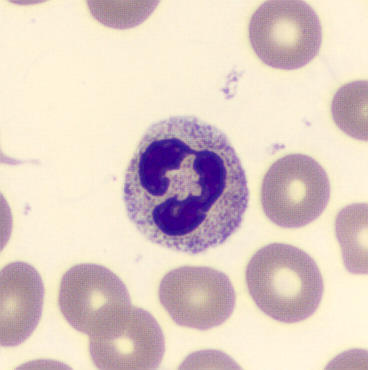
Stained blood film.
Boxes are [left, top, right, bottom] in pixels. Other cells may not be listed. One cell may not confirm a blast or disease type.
[122, 114, 251, 257]: neutrophil